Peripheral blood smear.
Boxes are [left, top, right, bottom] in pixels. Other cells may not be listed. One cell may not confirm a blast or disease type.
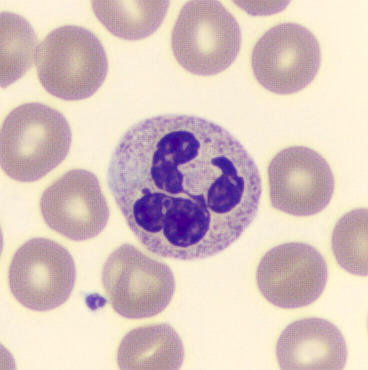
[105, 111, 264, 263]: neutrophil